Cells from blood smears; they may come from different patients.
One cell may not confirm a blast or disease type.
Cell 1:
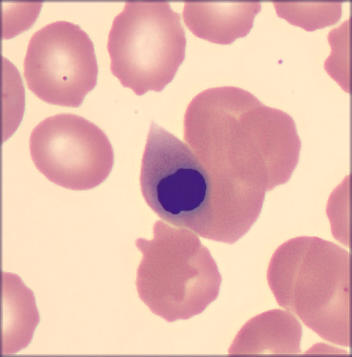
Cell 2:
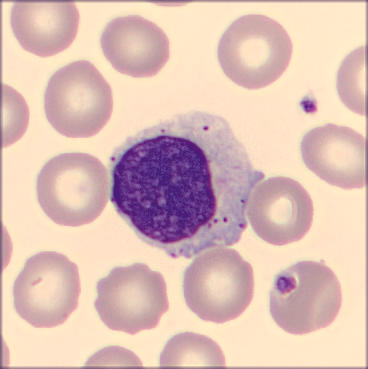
Cell 1: erythroblast
Cell 2: large granular lymphocyte